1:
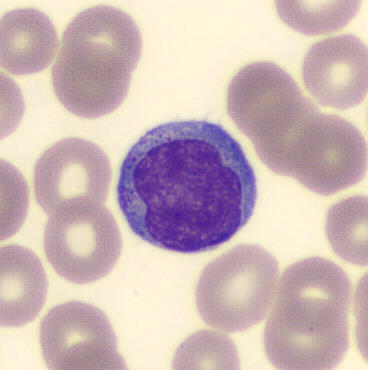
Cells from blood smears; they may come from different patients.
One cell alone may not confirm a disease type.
Hyperbasophilic/activated lymphocyte.
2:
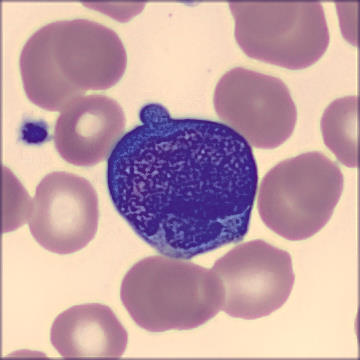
Myeloblast.
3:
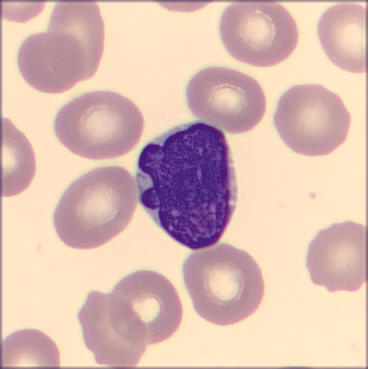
Lymphoblast.
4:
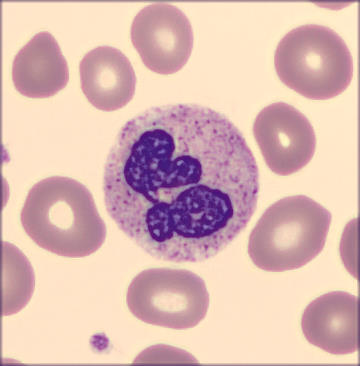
Neutrophil.
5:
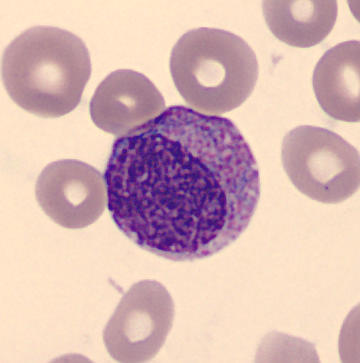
Myelocyte.
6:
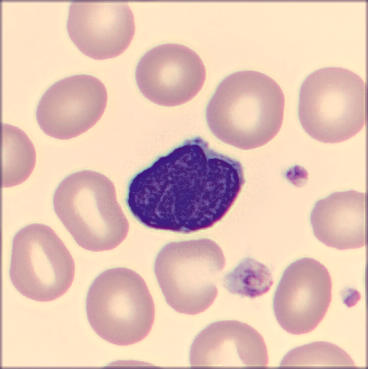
Sézary cell.
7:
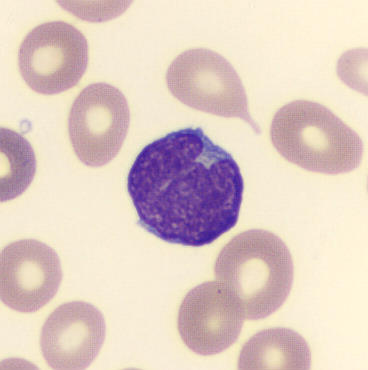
Mantle cell lymphoma cell.
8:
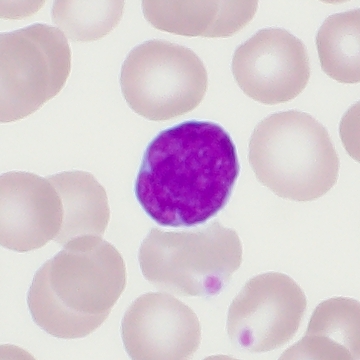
Follicular lymphoma cell.